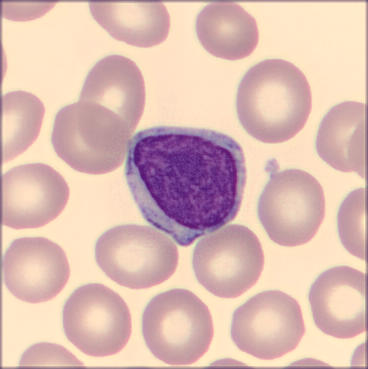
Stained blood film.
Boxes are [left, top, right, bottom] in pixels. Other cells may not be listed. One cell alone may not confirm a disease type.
[123, 124, 247, 245]: lymphocyte